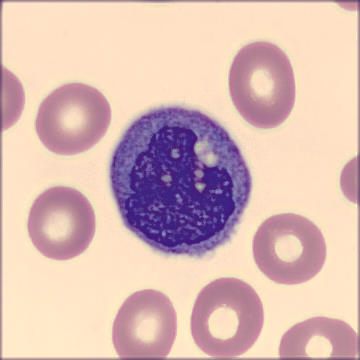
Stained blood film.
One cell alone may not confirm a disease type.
Classified as a monocyte.